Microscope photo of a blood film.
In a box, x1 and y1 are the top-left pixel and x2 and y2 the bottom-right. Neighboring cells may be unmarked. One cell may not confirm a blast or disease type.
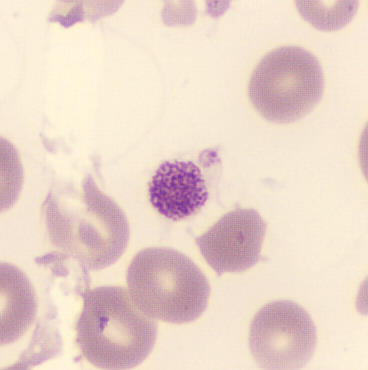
Giant platelet: x1=145 y1=156 x2=213 y2=220